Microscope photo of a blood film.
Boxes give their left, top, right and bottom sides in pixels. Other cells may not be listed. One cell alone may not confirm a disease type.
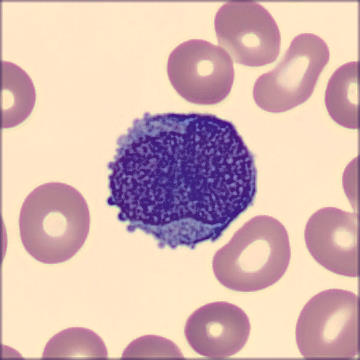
Acute promyelocytic leukemia (AML-M3) cell: left=105, top=110, right=259, bottom=252